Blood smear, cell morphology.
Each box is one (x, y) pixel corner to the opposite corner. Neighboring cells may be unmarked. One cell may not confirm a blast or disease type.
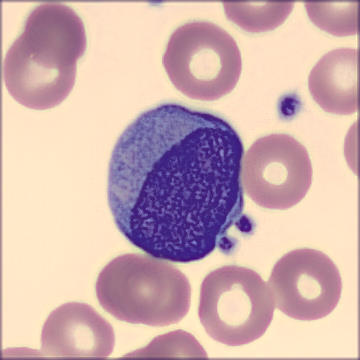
Myeloblast: (104, 102) to (245, 264)